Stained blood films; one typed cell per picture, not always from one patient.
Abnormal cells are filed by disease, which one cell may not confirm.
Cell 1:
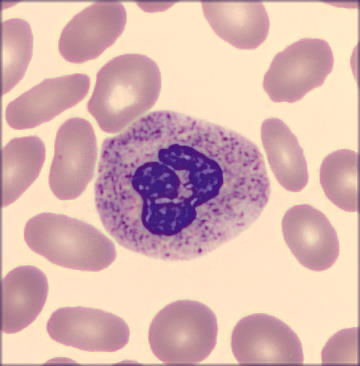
Neutrophil.
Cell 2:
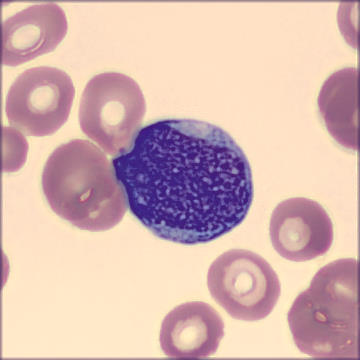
Undifferentiated blast.
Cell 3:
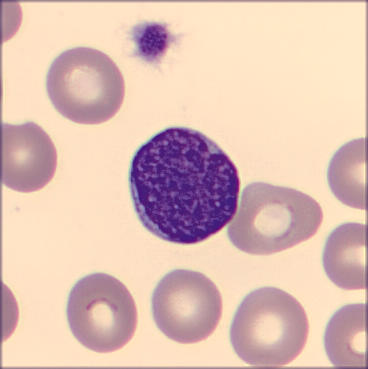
Lymphoblast.
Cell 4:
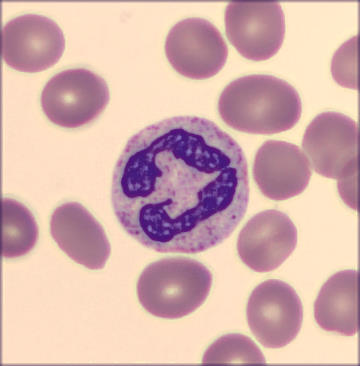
Neutrophil.